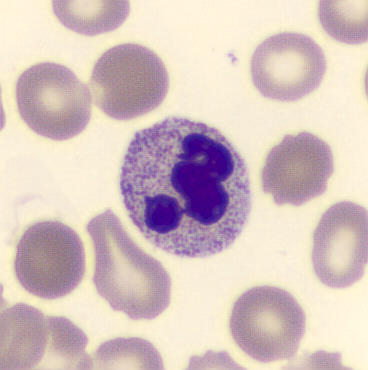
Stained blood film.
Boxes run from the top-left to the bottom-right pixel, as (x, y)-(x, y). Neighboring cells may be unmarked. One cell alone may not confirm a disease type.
(115, 113)-(256, 261): neutrophil